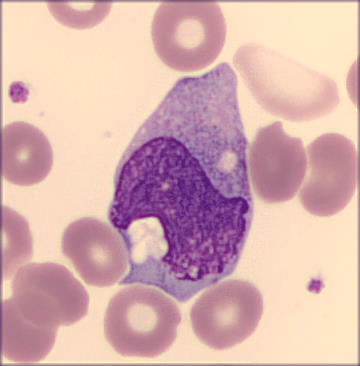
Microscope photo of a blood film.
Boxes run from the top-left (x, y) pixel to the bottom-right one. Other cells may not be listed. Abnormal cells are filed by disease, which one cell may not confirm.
(109, 62) to (257, 300): monocyte